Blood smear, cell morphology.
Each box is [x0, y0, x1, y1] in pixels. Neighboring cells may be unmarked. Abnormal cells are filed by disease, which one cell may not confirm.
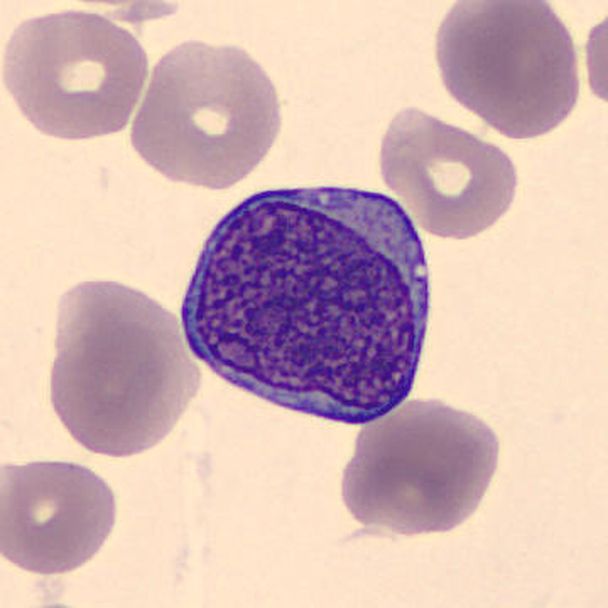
Myeloblast: [179, 181, 434, 423]